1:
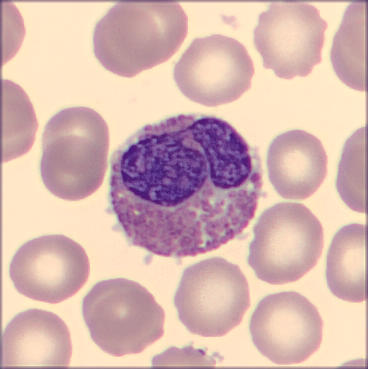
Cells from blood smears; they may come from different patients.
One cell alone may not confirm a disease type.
Eosinophil.
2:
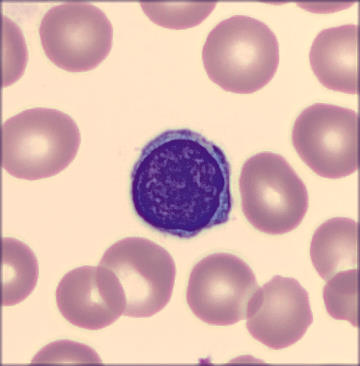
Lymphocyte.